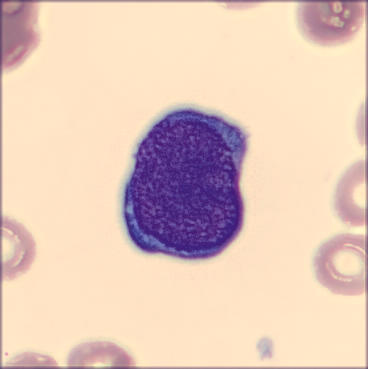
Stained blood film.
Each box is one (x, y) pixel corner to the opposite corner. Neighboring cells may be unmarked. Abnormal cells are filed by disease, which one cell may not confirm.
(118, 102) to (249, 261): lymphoblast